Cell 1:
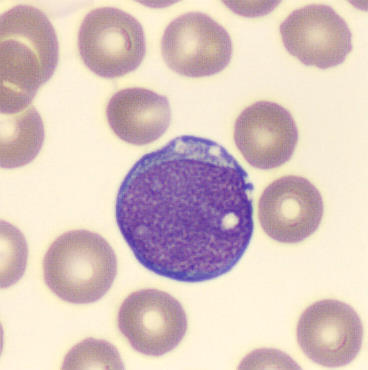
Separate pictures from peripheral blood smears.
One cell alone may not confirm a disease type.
Undifferentiated blast.
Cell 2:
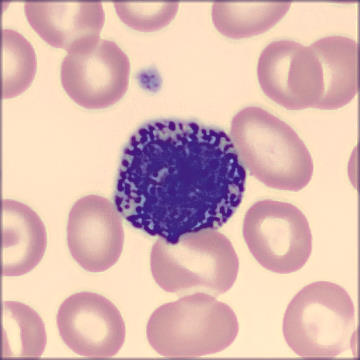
Basophil.